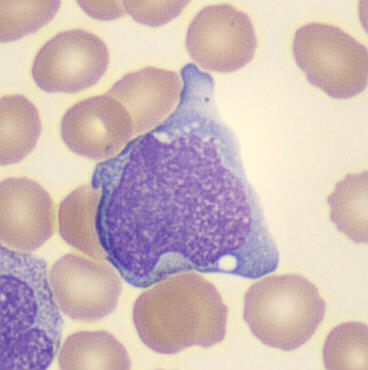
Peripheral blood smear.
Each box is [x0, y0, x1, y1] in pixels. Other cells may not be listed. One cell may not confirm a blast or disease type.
Myeloblast: [0, 238, 66, 369]
Myeloblast: [87, 103, 279, 292]